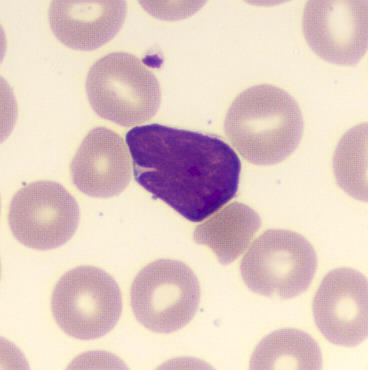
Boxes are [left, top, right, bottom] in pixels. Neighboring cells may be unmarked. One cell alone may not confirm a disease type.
Blood smear, cell morphology.
Follicular lymphoma cell: [125, 120, 241, 221]